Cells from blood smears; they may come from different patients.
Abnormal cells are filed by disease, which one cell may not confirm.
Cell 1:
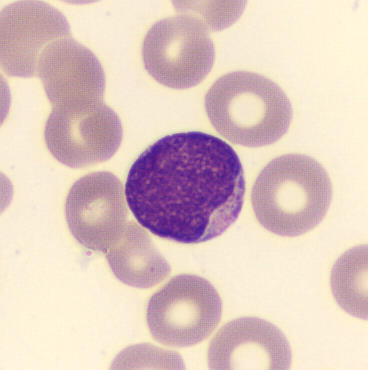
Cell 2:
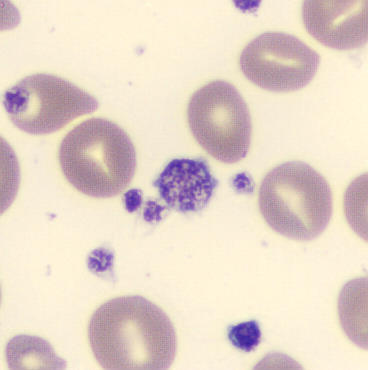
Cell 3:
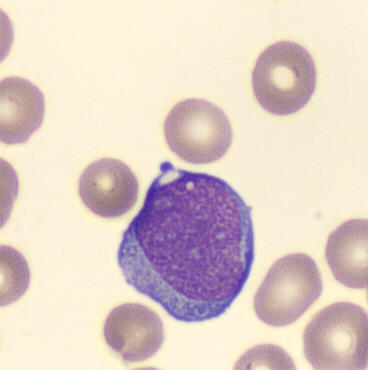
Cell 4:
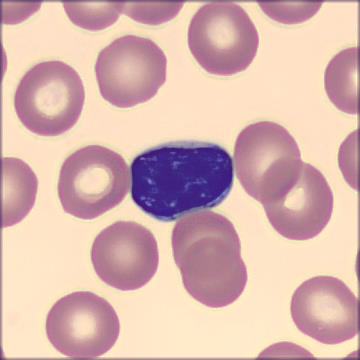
Cell 1: undifferentiated blast
Cell 2: giant platelet
Cell 3: undifferentiated blast
Cell 4: chronic lymphocytic leukemia cell